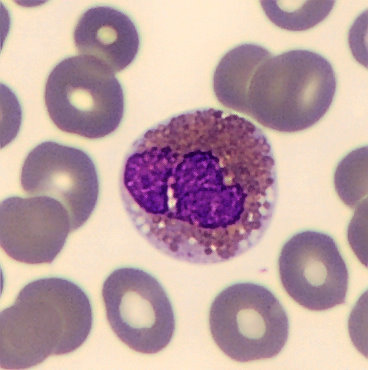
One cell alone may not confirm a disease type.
Stained blood film.
Classified as an eosinophil.